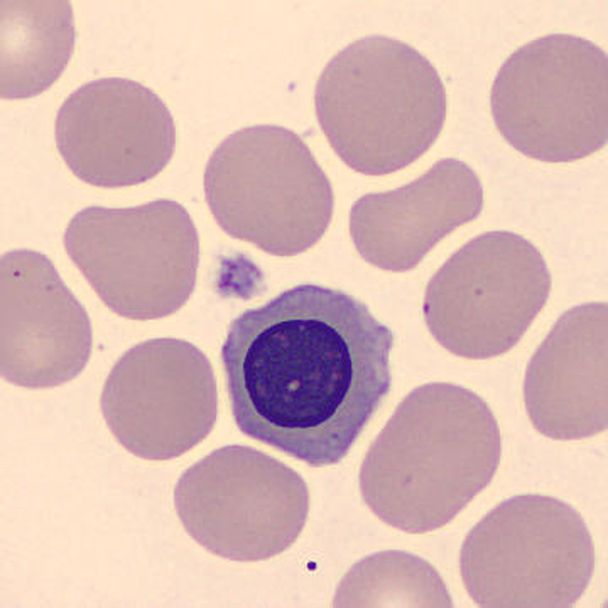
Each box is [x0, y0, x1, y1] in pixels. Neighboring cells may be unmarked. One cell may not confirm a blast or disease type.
Microscope photo of a blood film.
Erythroblast: [222, 281, 394, 467]